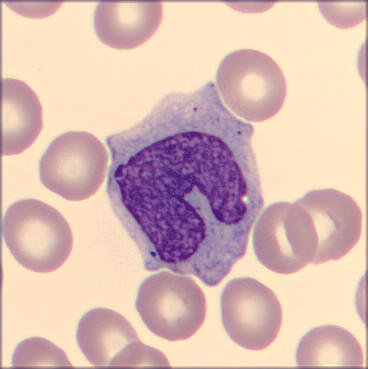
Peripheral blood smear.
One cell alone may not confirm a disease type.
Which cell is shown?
This is a monocyte.